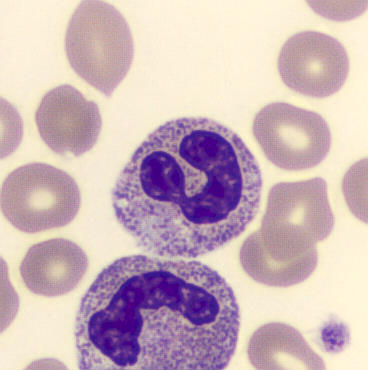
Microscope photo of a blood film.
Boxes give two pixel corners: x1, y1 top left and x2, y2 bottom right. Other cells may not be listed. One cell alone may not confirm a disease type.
Neutrophil: x1=74 y1=246 x2=244 y2=369
Neutrophil: x1=109 y1=114 x2=264 y2=263